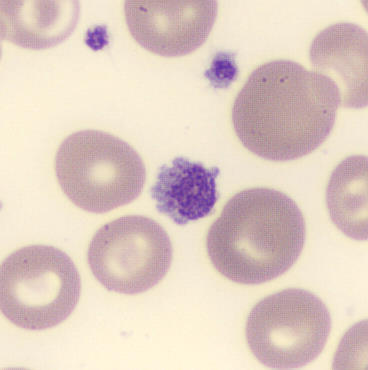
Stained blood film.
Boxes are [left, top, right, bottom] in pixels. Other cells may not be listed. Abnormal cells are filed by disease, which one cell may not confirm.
Giant platelet: [131, 149, 230, 228]